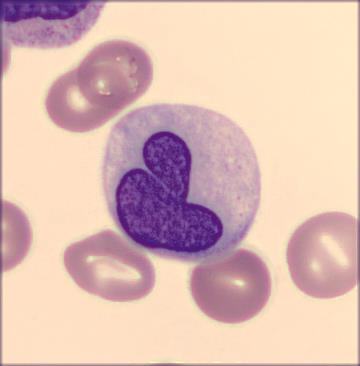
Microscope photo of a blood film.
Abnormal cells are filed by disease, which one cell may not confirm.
Monocyte.